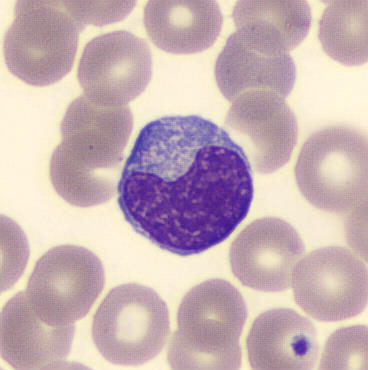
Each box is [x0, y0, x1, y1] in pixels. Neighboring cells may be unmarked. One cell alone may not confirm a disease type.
Blood smear, cell morphology.
Hyperbasophilic/activated lymphocyte: [116, 112, 257, 259]